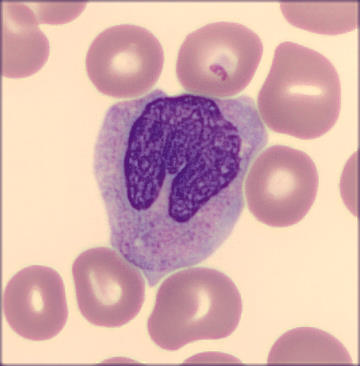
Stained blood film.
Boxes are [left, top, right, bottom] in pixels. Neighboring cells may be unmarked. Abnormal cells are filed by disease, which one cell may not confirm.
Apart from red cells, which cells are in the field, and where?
Monocyte: [91, 85, 260, 288]